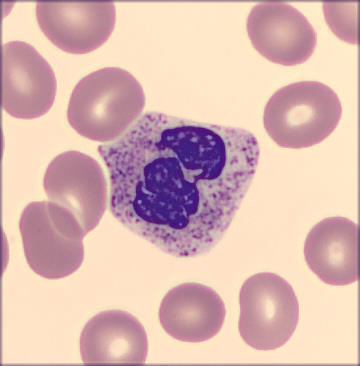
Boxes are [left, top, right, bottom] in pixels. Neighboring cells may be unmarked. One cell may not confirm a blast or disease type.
Blood smear, cell morphology.
Neutrophil: [99, 106, 259, 257]